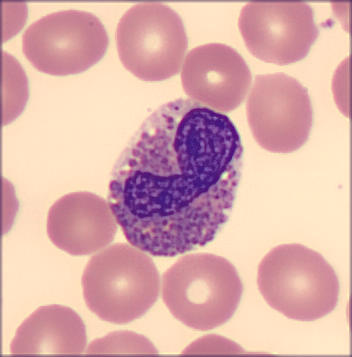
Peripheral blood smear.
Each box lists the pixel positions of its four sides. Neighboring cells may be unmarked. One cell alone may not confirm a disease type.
left=107, top=96, right=246, bottom=258: eosinophil